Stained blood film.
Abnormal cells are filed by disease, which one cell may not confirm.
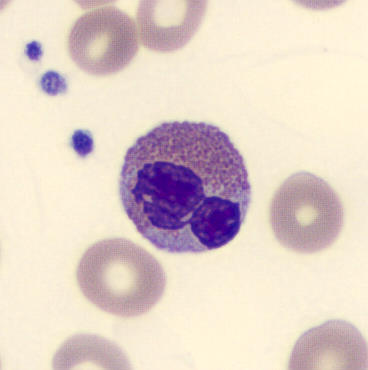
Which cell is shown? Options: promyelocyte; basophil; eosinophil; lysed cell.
The cell is an eosinophil.